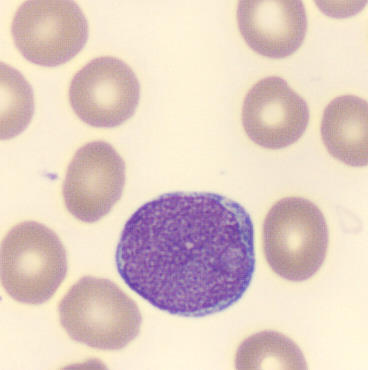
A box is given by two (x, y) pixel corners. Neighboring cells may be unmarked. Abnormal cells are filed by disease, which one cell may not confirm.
Peripheral blood smear.
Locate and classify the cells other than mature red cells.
Undifferentiated blast: (114, 187)-(258, 319)